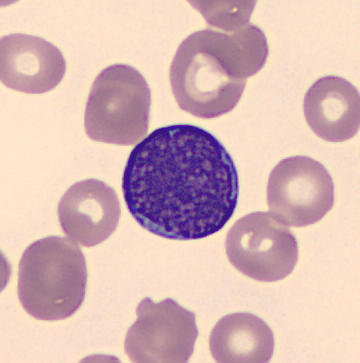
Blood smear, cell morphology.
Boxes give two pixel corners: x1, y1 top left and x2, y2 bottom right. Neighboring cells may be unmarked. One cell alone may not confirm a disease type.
Lymphoblast: x1=120 y1=122 x2=241 y2=242